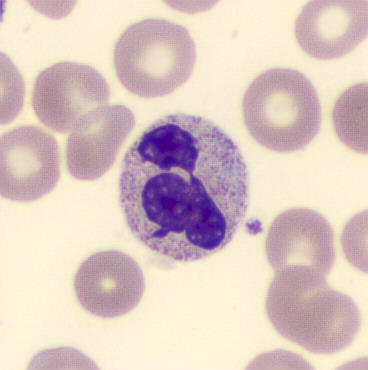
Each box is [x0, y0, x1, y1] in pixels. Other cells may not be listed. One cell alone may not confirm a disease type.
Microscope photo of a blood film.
Neutrophil: [115, 111, 251, 265]